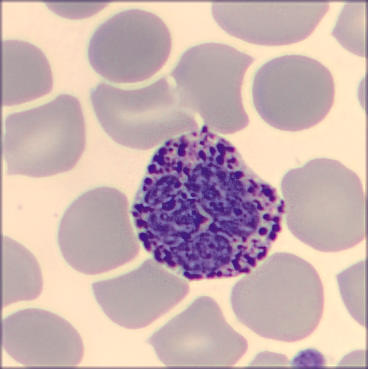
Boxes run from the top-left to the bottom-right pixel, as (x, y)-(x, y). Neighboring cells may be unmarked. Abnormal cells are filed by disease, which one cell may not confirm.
Stained blood film.
(127, 126)-(282, 282): basophil